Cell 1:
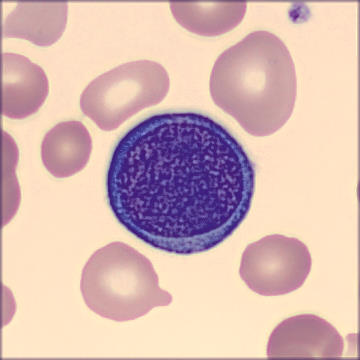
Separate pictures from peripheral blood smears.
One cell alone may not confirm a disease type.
Lymphoblast.
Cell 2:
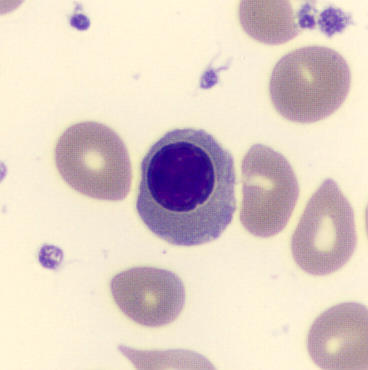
Erythroblast.
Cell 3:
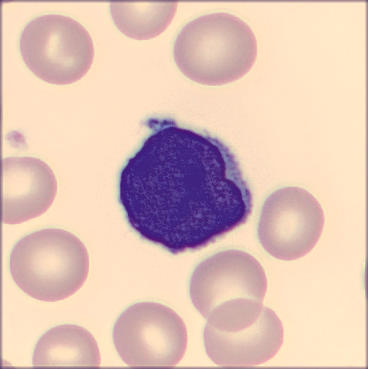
Sézary cell.
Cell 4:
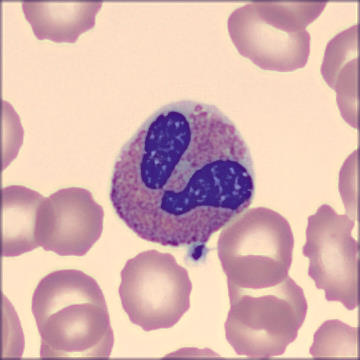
Eosinophil.